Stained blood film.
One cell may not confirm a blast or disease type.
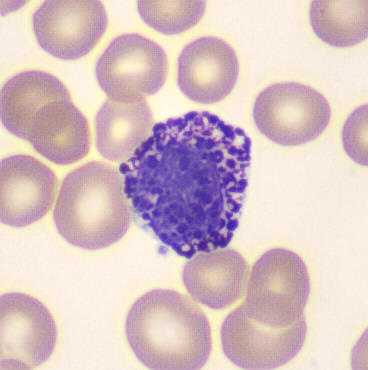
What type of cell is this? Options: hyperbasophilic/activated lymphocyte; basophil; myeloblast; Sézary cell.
Basophil.